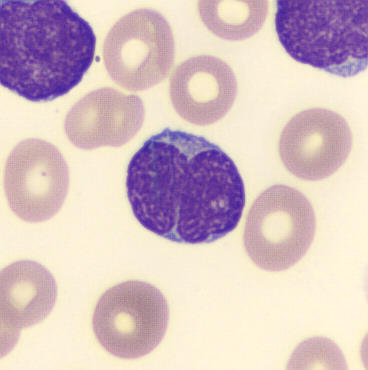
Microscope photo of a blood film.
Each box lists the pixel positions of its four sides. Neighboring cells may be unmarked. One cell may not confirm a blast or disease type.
3 cells are marked: mantle cell lymphoma cell (3).
Mantle cell lymphoma cell: left=0, top=0, right=97, bottom=104
Mantle cell lymphoma cell: left=123, top=125, right=247, bottom=246
Mantle cell lymphoma cell: left=267, top=0, right=359, bottom=96